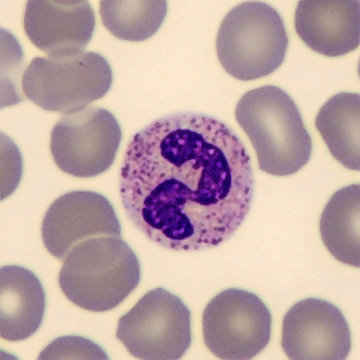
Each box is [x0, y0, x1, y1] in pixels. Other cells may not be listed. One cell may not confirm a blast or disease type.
Microscope photo of a blood film.
Neutrophil: [117, 108, 256, 256]